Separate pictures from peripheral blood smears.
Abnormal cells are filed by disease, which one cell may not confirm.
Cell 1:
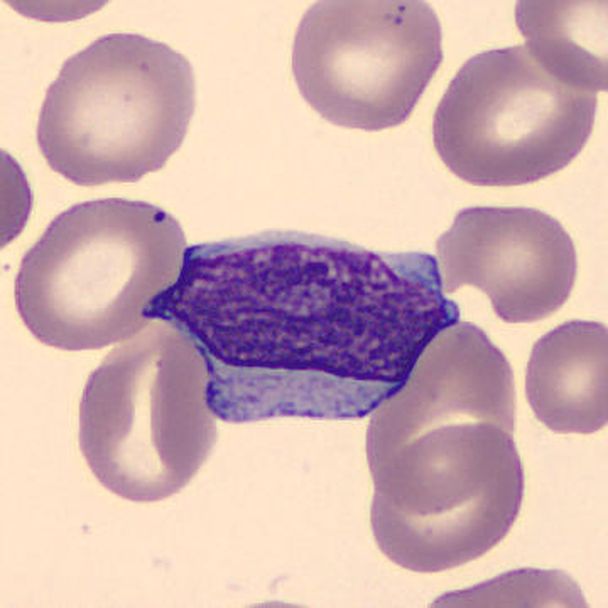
Myeloblast.
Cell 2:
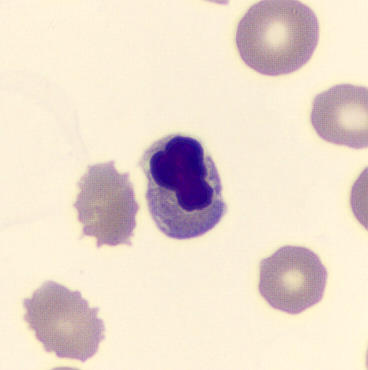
Erythroblast.
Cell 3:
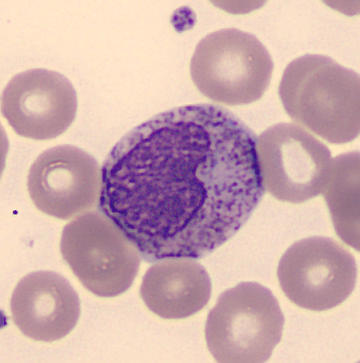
Metamyelocyte.